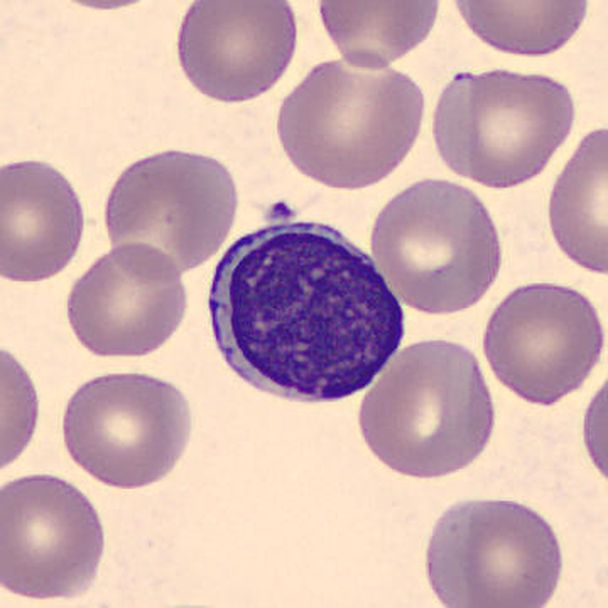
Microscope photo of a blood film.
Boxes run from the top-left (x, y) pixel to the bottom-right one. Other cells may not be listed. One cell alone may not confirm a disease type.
Lymphocyte: (209, 216) to (403, 403)